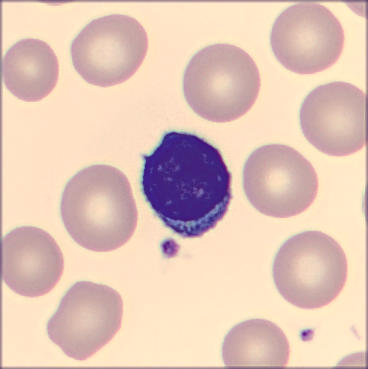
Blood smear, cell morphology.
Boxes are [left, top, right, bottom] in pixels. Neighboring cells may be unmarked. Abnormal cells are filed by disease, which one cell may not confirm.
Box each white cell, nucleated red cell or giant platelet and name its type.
Chronic lymphocytic leukemia cell: [139, 128, 232, 238]